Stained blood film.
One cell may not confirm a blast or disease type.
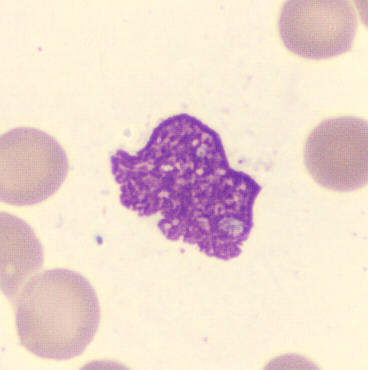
This is a lysed cell.